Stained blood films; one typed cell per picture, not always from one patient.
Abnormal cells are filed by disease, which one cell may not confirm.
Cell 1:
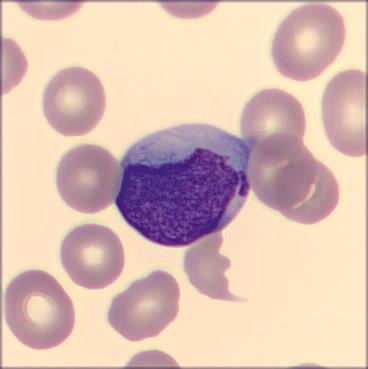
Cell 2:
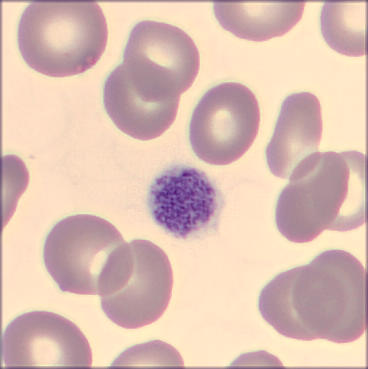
Cell 1: lymphocyte
Cell 2: giant platelet